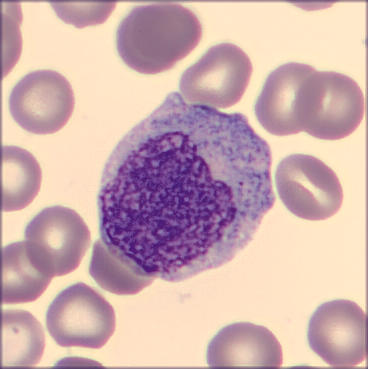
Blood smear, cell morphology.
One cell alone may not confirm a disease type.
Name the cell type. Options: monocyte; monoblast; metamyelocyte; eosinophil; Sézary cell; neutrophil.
Monocyte.